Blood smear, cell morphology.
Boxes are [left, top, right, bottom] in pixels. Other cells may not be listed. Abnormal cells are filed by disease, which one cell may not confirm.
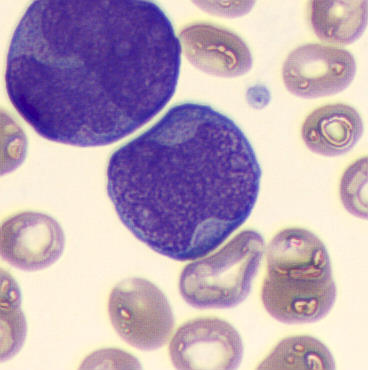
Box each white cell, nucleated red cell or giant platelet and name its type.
Acute promyelocytic leukemia (AML-M3) cell: [3, 0, 184, 151]
Acute promyelocytic leukemia (AML-M3) cell: [101, 96, 270, 265]